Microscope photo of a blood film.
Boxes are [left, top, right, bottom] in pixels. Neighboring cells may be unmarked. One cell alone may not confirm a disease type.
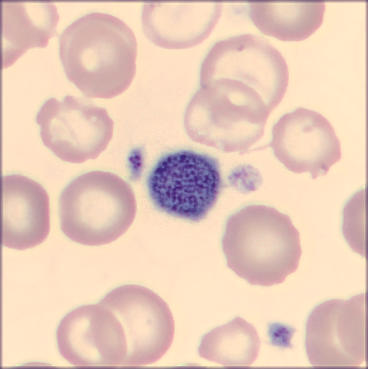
[147, 147, 222, 221]: giant platelet